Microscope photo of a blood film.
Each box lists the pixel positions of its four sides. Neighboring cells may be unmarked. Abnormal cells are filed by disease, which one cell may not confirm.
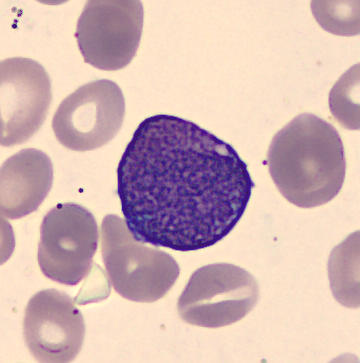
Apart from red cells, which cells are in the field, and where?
Acute promyelocytic leukemia (AML-M3) cell: left=113, top=112, right=254, bottom=255